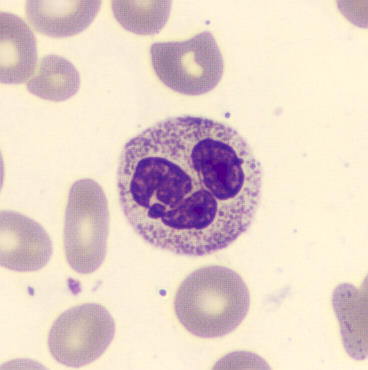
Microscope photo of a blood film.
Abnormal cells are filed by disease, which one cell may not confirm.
Neutrophil.